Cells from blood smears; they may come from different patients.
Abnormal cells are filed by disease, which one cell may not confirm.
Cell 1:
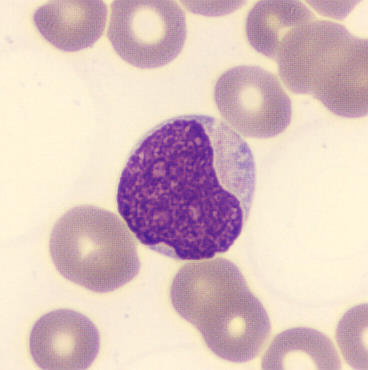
Myeloblast.
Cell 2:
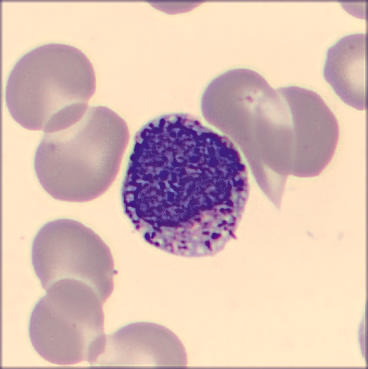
Basophil.
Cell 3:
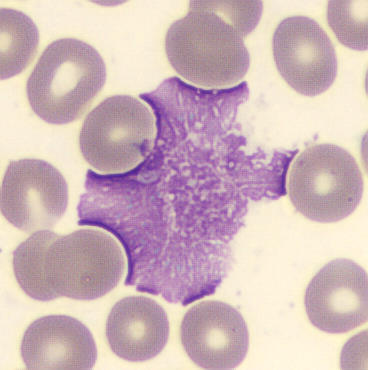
Lysed cell.